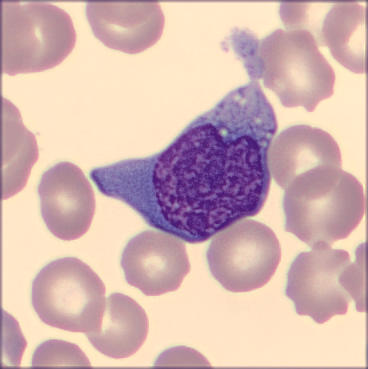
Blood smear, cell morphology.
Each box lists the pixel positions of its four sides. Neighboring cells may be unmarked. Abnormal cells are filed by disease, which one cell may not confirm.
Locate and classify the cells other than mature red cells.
Hyperbasophilic/activated lymphocyte: left=91, top=81, right=276, bottom=246